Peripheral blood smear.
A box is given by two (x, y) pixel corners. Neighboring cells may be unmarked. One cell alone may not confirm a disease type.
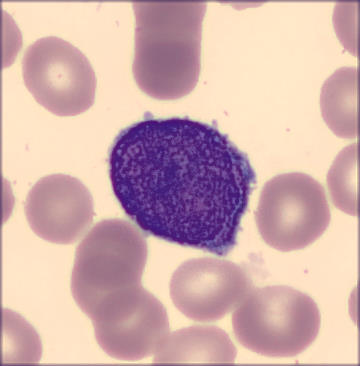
Acute promyelocytic leukemia (AML-M3) cell: (105, 114)-(256, 257)